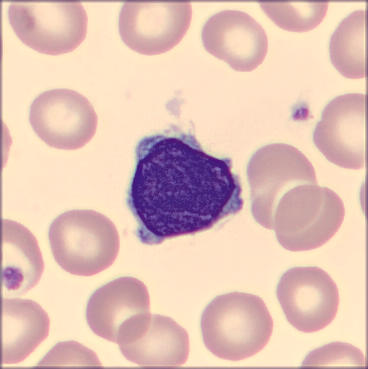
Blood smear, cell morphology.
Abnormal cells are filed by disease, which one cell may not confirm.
This is a lymphocyte.